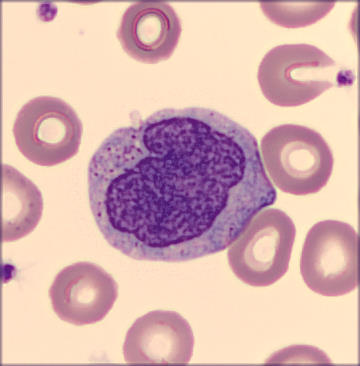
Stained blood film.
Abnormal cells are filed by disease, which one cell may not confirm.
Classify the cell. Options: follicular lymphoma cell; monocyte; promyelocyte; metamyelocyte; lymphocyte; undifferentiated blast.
The cell is a monocyte.